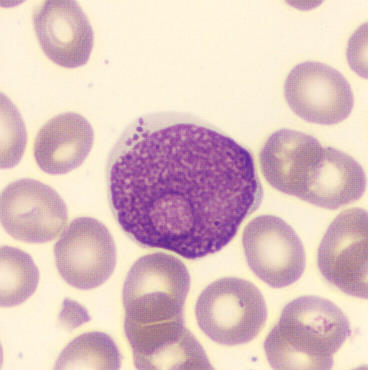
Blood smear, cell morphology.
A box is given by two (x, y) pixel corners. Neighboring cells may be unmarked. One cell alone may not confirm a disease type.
Lymphoblast: (104, 106)-(261, 261)